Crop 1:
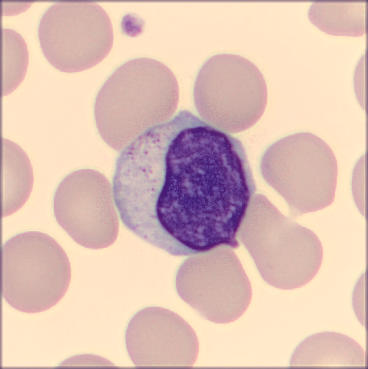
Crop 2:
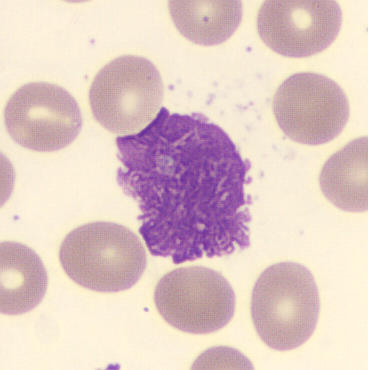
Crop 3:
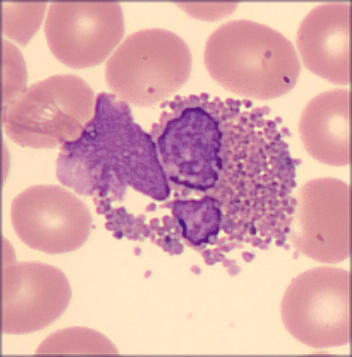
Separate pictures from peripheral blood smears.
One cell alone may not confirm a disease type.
Crop 1: large granular lymphocyte
Crop 2: lysed cell
Crop 3: eosinophil